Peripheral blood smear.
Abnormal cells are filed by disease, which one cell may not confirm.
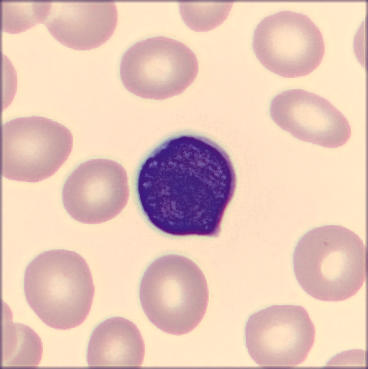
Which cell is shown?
Sézary cell.